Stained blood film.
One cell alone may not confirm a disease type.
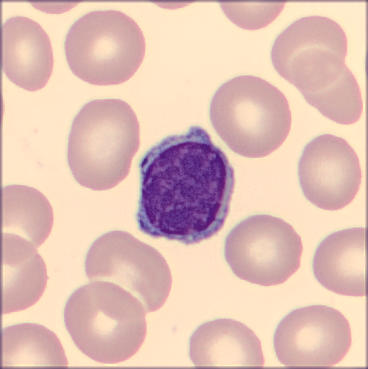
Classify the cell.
The cell is a lymphocyte.